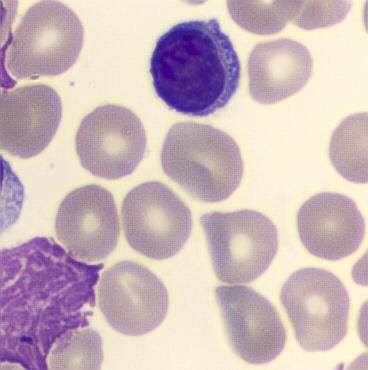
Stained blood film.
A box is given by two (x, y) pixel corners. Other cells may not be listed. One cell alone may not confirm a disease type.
(0, 243)-(128, 344): lysed cell
(147, 14)-(242, 119): chronic lymphocytic leukemia cell